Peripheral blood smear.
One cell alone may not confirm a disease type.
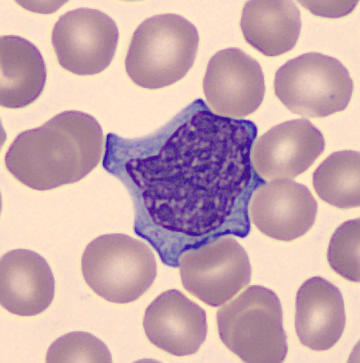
Cell type: hyperbasophilic/activated lymphocyte.